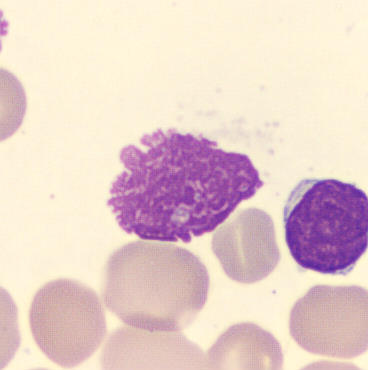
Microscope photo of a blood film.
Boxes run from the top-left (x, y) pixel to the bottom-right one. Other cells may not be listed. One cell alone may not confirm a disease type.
(105, 124) to (260, 246): lysed cell